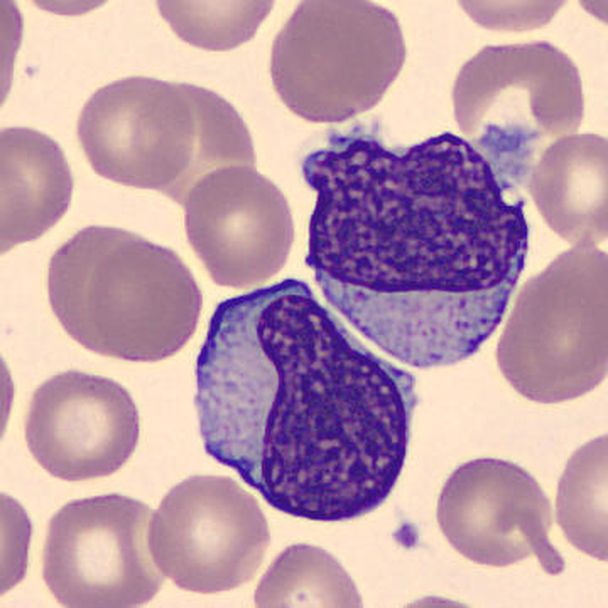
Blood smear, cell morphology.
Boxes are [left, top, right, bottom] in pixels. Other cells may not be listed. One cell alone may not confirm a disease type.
Marginal zone lymphoma cell: [190, 275, 422, 525]
Marginal zone lymphoma cell: [300, 120, 532, 368]